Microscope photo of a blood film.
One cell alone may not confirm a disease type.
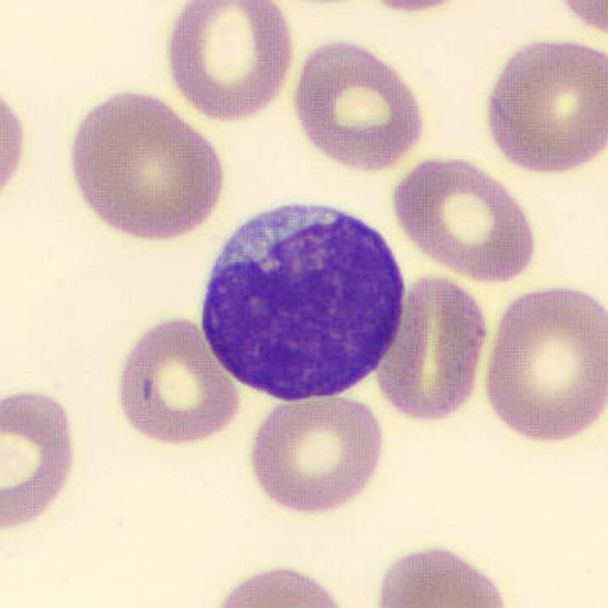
Classified as a myeloblast.